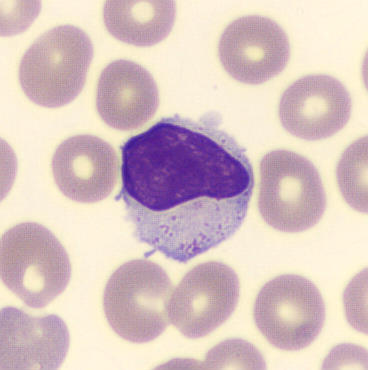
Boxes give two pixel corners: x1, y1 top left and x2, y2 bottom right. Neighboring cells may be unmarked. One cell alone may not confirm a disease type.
Blood smear, cell morphology.
x1=118 y1=112 x2=258 y2=265: large granular lymphocyte